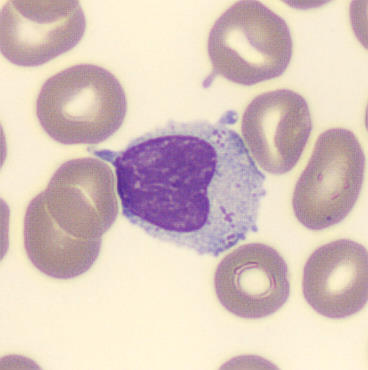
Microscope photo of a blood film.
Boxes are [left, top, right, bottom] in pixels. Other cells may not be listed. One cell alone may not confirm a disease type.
[113, 116, 267, 259]: large granular lymphocyte